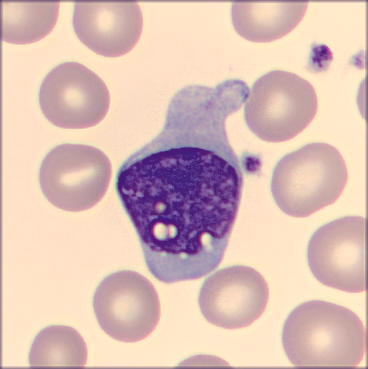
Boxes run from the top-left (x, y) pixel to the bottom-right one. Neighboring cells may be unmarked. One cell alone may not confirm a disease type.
Microscope photo of a blood film.
Chronic lymphocytic leukemia cell: (114, 89) to (243, 288)